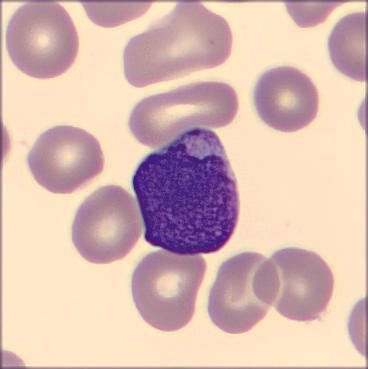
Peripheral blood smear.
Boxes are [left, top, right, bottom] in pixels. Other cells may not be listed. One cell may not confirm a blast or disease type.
[129, 125, 241, 257]: myeloblast